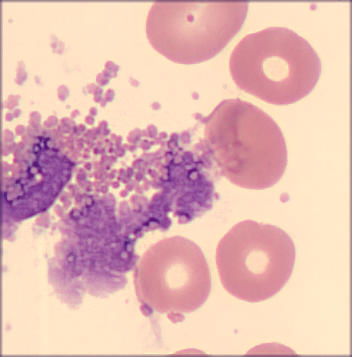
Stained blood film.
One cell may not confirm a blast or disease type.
Classified as an eosinophil.